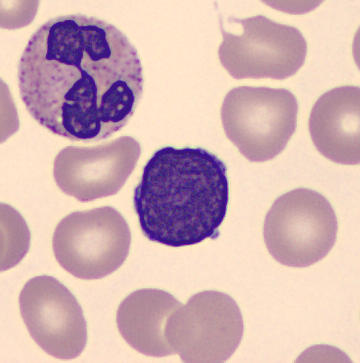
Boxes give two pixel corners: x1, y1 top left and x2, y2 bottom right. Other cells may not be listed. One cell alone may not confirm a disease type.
Blood smear, cell morphology.
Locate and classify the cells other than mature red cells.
Neutrophil: x1=13 y1=12 x2=134 y2=142
Sézary cell: x1=132 y1=142 x2=230 y2=247